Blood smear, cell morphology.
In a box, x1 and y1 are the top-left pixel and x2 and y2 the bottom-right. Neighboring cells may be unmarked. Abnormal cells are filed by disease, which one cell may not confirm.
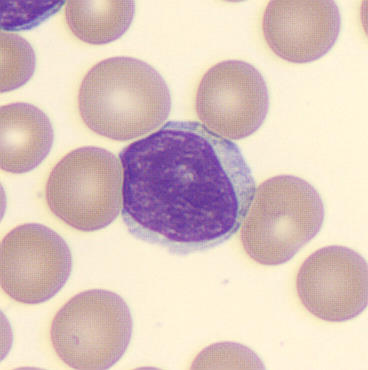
Mantle cell lymphoma cell: x1=116 y1=117 x2=257 y2=258